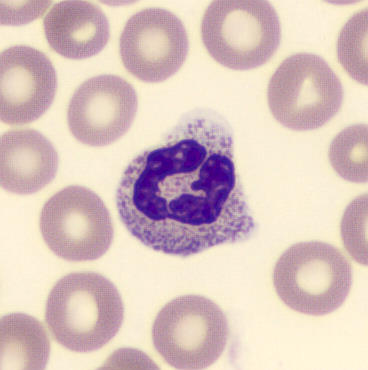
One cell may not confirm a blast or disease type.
Blood smear, cell morphology.
Cell type: neutrophil.